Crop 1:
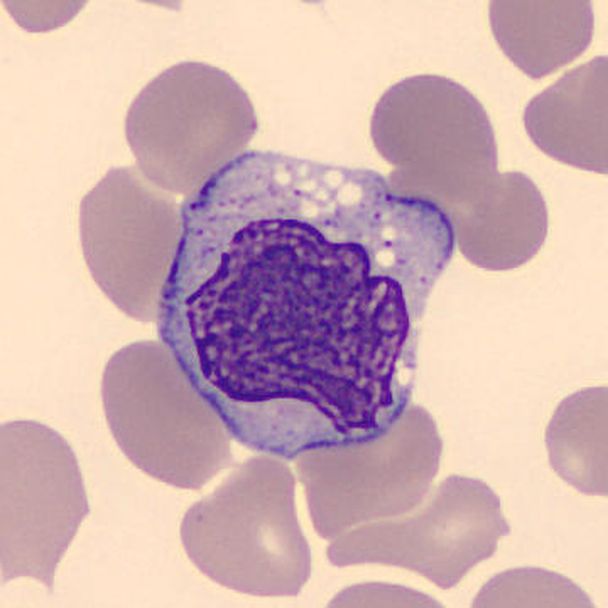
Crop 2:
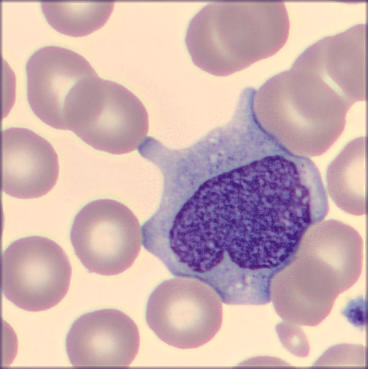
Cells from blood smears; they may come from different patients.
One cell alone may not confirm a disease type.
Crop 1: monocyte
Crop 2: monocyte